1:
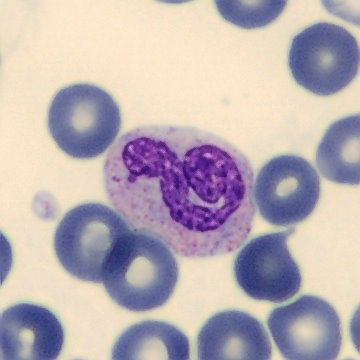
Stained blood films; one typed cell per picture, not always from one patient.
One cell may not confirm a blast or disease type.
Neutrophil.
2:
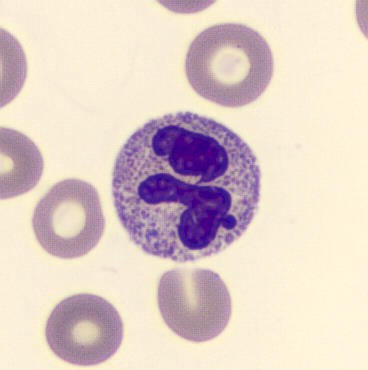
Neutrophil.